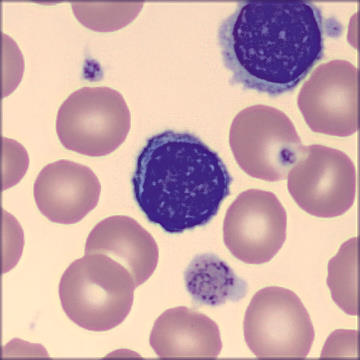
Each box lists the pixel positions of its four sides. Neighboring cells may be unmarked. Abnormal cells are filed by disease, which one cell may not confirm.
Blood smear, cell morphology.
Chronic lymphocytic leukemia cell: left=131, top=127, right=231, bottom=233
Chronic lymphocytic leukemia cell: left=218, top=0, right=325, bottom=96